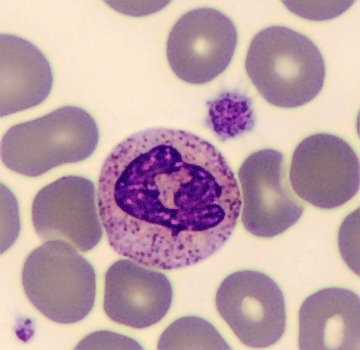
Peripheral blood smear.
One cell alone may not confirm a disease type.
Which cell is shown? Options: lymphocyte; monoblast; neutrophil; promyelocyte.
Neutrophil.